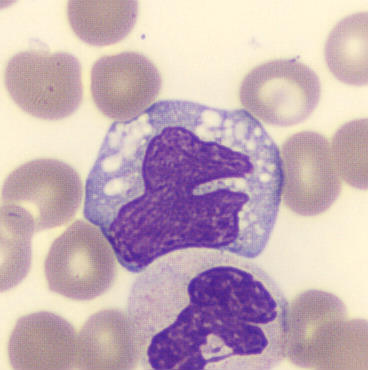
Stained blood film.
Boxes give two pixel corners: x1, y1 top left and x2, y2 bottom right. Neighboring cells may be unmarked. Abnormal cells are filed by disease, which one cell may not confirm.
x1=82 y1=94 x2=288 y2=277: monocyte